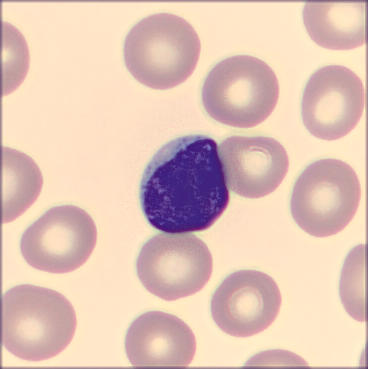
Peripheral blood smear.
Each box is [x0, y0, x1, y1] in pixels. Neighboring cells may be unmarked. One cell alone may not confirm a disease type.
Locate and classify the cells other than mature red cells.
Chronic lymphocytic leukemia cell: [136, 133, 229, 234]